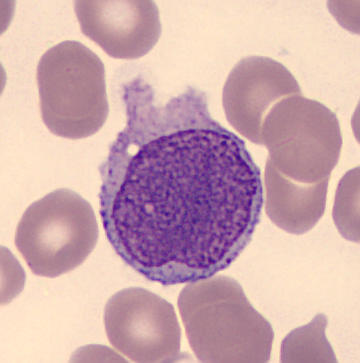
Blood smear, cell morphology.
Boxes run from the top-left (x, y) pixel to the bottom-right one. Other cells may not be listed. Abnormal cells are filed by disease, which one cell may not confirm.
Monoblast: (95, 85) to (262, 287)